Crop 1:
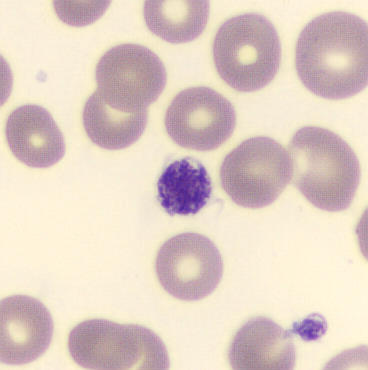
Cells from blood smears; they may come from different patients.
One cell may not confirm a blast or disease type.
Giant platelet.
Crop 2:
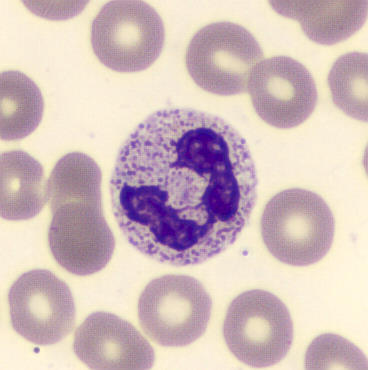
Neutrophil.
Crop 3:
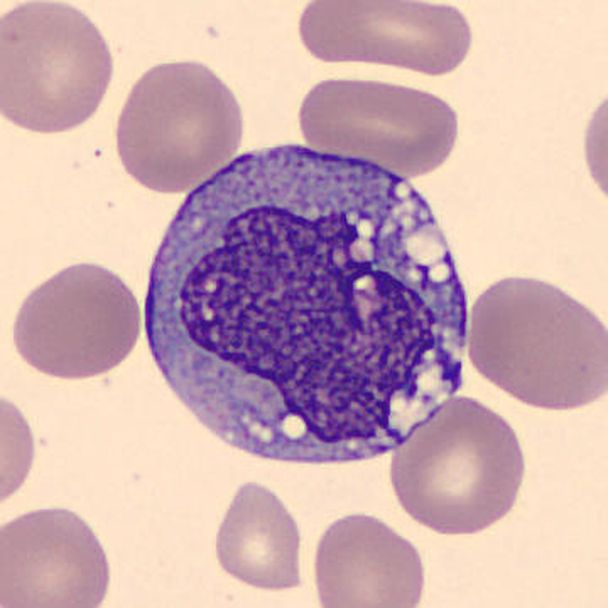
Monoblast.